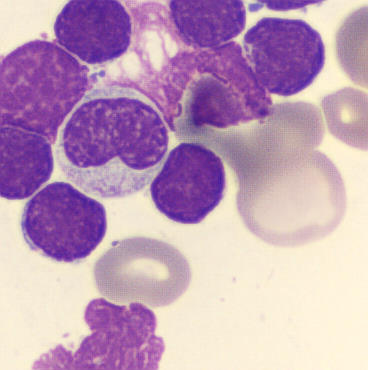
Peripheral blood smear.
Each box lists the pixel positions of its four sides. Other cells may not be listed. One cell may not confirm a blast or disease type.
left=40, top=88, right=173, bottom=195: metamyelocyte
left=144, top=140, right=253, bottom=255: follicular lymphoma cell
left=243, top=3, right=328, bottom=100: follicular lymphoma cell
3 cells are marked: follicular lymphoma cell (2) and metamyelocyte (1).